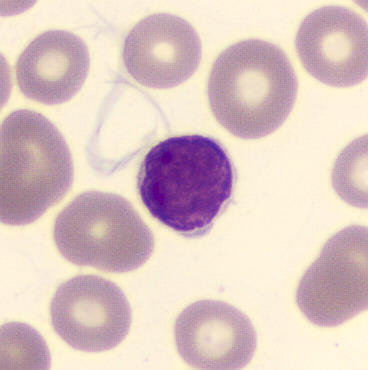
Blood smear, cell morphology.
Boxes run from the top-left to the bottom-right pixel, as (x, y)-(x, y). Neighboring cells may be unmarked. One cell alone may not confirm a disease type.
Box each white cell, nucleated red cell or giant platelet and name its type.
Lymphocyte: (136, 126)-(237, 232)